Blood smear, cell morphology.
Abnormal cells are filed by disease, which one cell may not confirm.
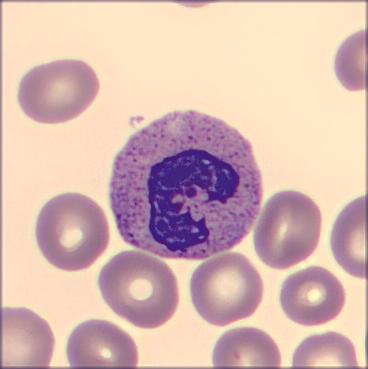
Neutrophil.